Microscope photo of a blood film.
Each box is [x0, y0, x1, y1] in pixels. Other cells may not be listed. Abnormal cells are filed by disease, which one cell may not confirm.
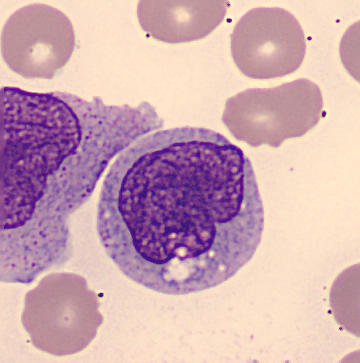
Monoblast: [92, 123, 267, 296]